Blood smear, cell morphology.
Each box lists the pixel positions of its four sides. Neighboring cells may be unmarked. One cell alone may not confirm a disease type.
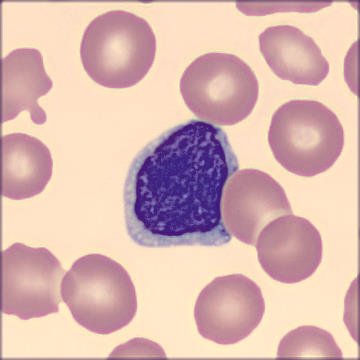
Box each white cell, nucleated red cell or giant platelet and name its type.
Chronic lymphocytic leukemia cell: left=122, top=119, right=239, bottom=249